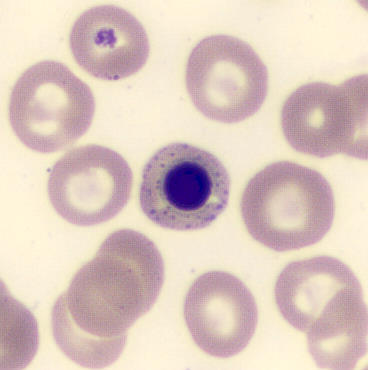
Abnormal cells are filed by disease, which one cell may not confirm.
Microscope photo of a blood film.
Erythroblast.